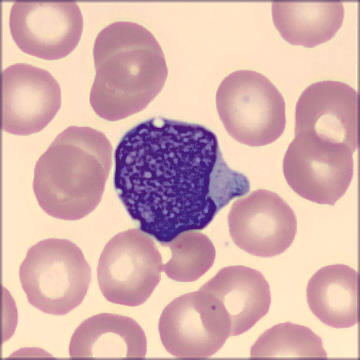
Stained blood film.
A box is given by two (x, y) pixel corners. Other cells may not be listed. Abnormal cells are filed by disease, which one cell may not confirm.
Undifferentiated blast: (113, 113)-(243, 245)